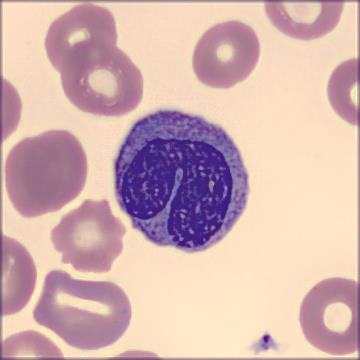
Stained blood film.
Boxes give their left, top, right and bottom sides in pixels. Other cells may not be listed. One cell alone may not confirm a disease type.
Monocyte: left=112, top=106, right=251, bottom=254